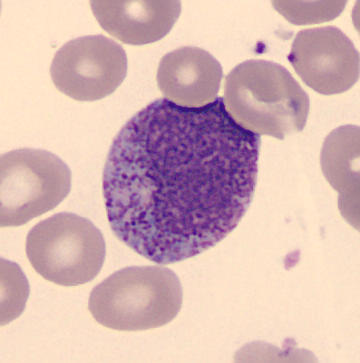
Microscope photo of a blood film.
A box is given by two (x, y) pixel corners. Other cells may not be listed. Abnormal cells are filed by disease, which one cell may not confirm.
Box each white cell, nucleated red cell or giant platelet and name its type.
Promyelocyte: (99, 93)-(261, 263)